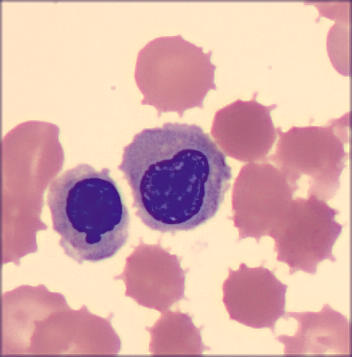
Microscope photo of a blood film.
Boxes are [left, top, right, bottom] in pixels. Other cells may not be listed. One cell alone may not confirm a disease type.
[48, 162, 129, 264]: erythroblast
[121, 120, 230, 234]: erythroblast